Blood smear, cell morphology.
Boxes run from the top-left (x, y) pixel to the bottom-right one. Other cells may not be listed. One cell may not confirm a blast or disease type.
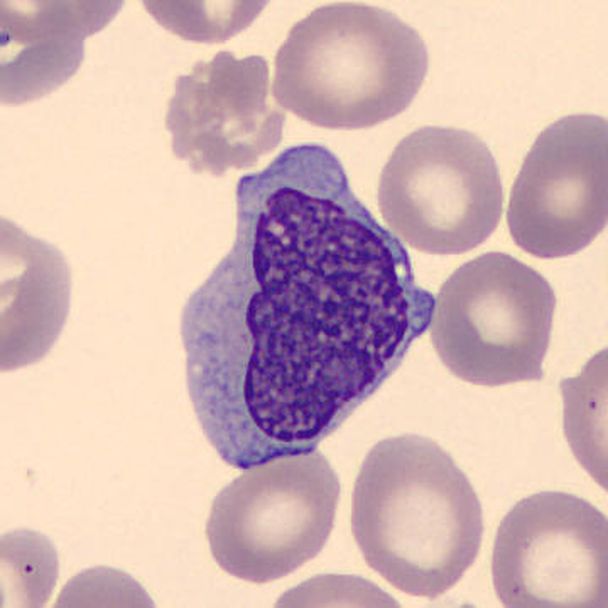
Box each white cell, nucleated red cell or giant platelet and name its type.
Monoblast: (180, 143) to (431, 473)